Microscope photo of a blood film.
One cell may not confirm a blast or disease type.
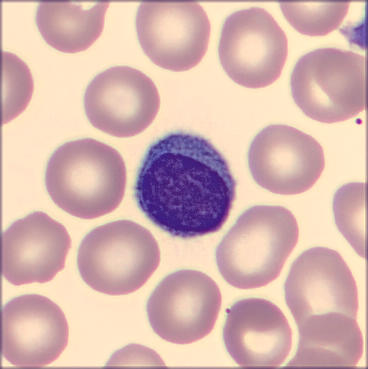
Lymphocyte.